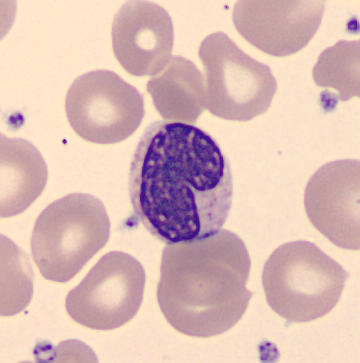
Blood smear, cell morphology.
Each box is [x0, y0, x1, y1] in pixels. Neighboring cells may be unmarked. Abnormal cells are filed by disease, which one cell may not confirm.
[127, 119, 234, 244]: metamyelocyte